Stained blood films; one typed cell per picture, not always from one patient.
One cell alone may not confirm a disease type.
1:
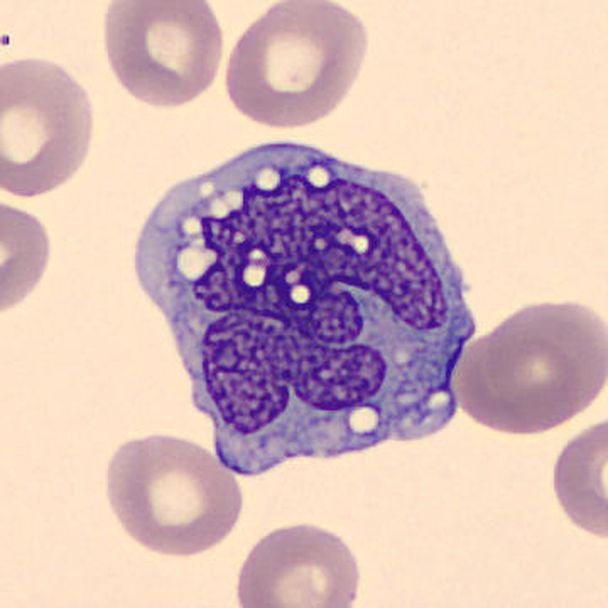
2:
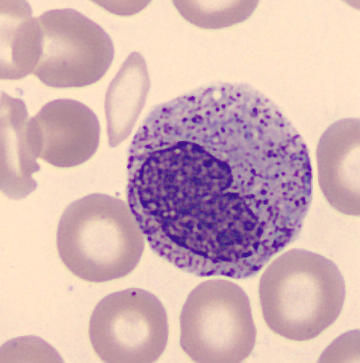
1: monoblast
2: metamyelocyte